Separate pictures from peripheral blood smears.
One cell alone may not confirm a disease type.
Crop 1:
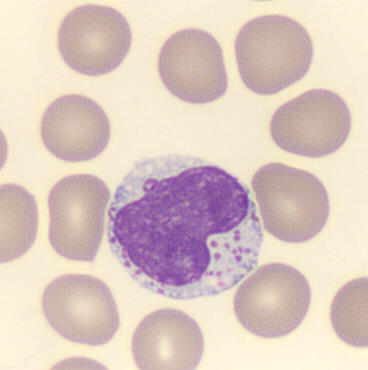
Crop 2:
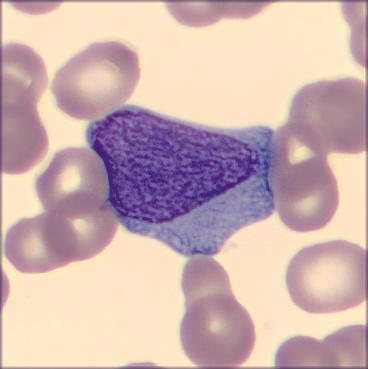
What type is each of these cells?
Crop 1: large granular lymphocyte
Crop 2: myeloblast